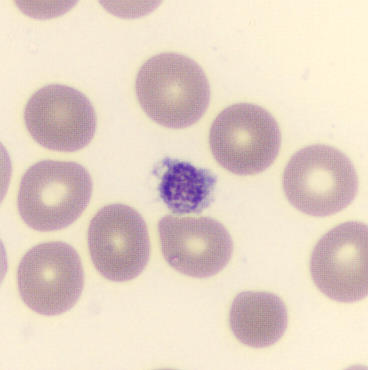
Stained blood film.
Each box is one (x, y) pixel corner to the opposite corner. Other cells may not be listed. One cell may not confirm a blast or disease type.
Giant platelet: (161, 142) to (234, 224)